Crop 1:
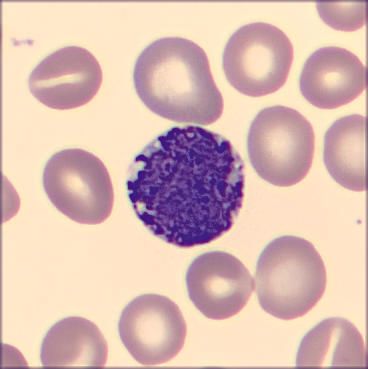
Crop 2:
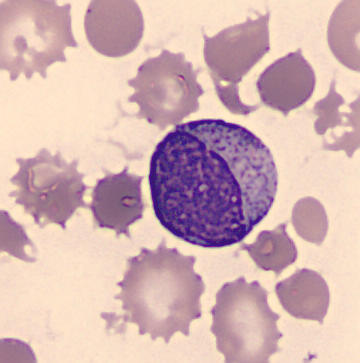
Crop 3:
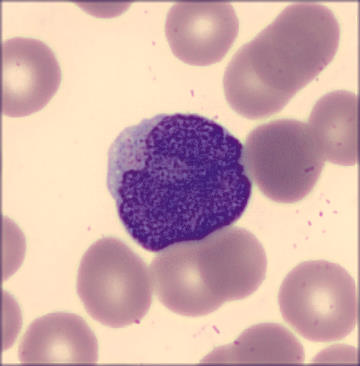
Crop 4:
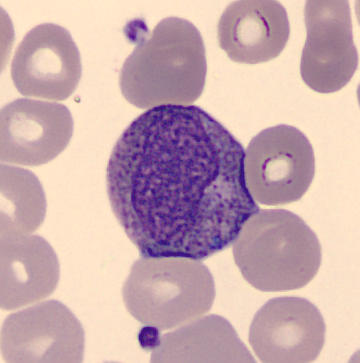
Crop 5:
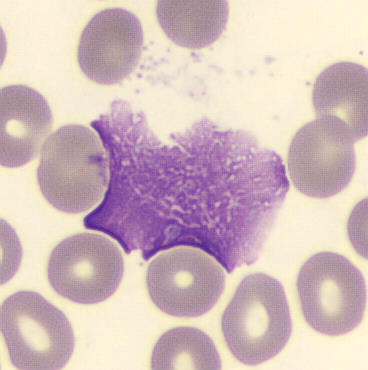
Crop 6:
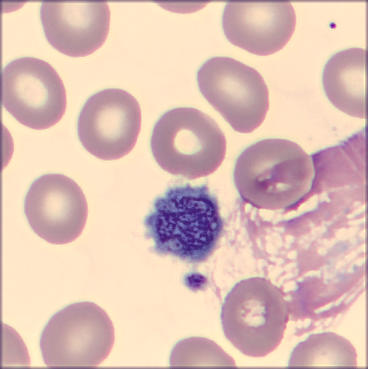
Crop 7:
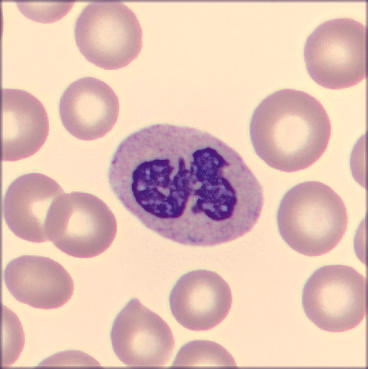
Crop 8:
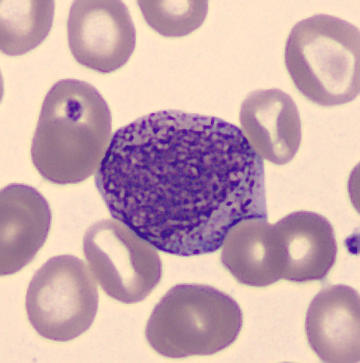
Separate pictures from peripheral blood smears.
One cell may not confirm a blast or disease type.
Crop 1: basophil
Crop 2: myelocyte
Crop 3: acute promyelocytic leukemia (AML-M3) cell
Crop 4: promyelocyte
Crop 5: lysed cell
Crop 6: giant platelet
Crop 7: neutrophil
Crop 8: promyelocyte